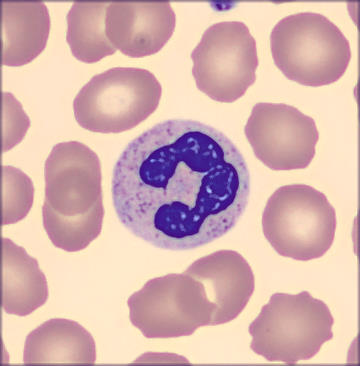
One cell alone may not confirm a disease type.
Blood smear, cell morphology.
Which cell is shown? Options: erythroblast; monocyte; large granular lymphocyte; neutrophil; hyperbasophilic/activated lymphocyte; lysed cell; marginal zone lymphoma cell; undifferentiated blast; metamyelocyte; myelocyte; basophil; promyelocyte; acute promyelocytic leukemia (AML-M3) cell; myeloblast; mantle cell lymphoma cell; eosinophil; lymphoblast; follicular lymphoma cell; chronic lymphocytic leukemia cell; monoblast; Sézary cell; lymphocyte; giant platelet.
The cell is a neutrophil.